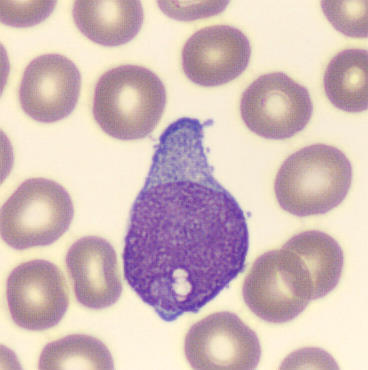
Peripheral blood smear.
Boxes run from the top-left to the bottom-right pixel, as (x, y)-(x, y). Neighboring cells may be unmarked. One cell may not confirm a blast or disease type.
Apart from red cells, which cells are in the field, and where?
Undifferentiated blast: (116, 113)-(253, 323)